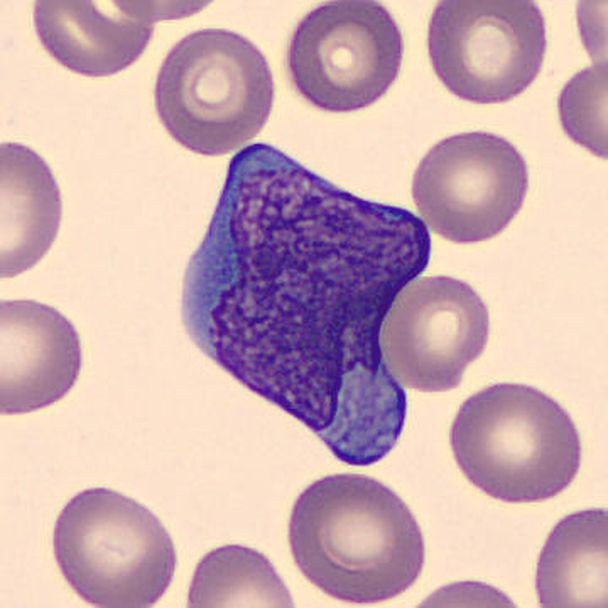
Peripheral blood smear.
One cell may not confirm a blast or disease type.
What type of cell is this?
Myeloblast.